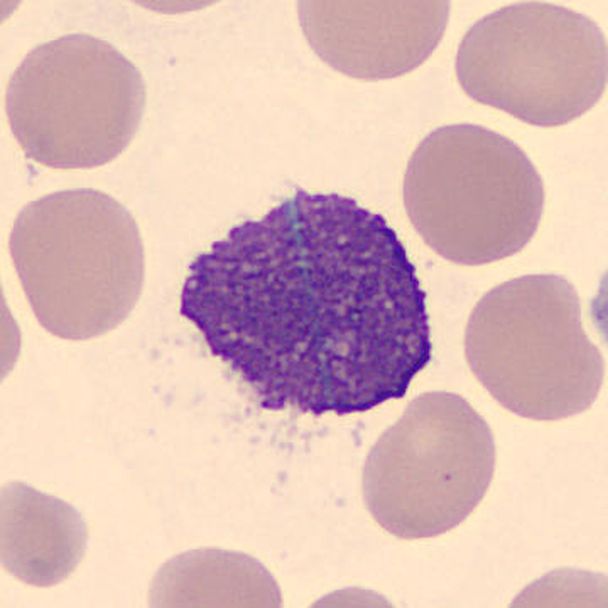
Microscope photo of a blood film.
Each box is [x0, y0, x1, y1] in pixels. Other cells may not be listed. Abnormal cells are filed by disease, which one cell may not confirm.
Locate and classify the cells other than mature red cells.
Lysed cell: [179, 186, 433, 419]